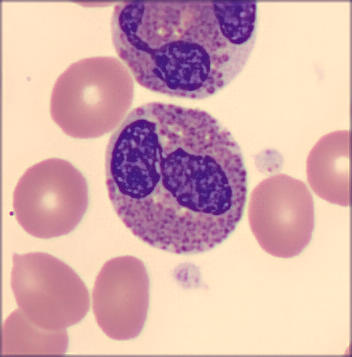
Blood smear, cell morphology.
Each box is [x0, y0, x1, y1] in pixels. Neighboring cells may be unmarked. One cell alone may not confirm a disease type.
[104, 99, 249, 254]: eosinophil
[110, 0, 260, 100]: eosinophil